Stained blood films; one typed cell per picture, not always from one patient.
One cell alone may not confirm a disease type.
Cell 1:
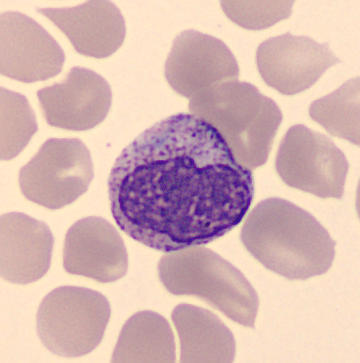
Myelocyte.
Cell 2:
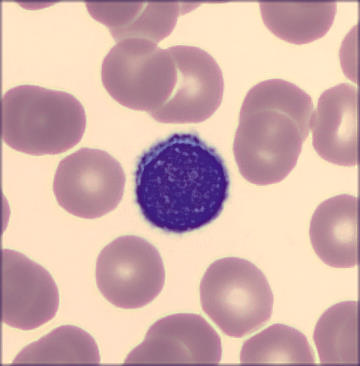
Lymphocyte.